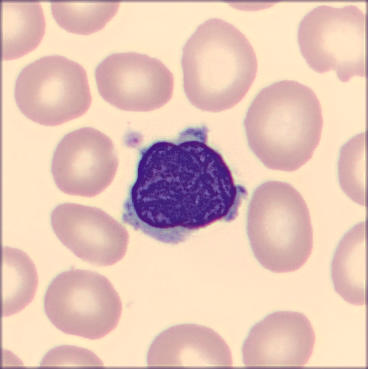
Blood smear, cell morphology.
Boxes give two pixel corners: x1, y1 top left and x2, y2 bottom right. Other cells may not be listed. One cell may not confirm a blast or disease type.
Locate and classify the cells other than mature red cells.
Sézary cell: x1=124 y1=124 x2=242 y2=246